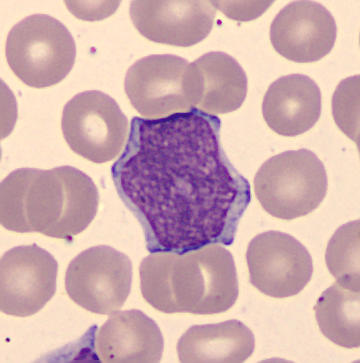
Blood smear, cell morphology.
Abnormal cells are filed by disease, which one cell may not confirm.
Mantle cell lymphoma cell.